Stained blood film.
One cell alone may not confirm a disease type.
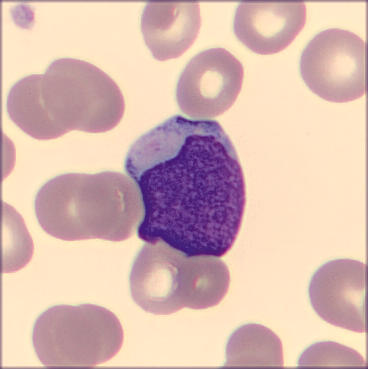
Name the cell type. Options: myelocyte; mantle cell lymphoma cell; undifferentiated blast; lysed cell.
Undifferentiated blast.